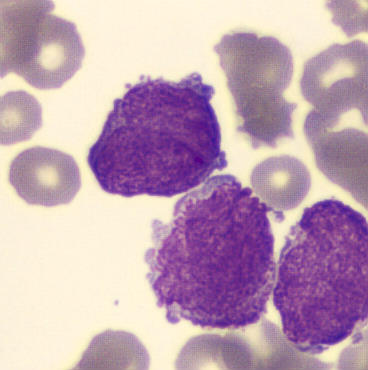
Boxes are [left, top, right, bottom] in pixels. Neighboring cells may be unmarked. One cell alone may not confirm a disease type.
Peripheral blood smear.
3 cells are marked: acute promyelocytic leukemia (AML-M3) cell (3).
Acute promyelocytic leukemia (AML-M3) cell: [85, 71, 226, 201]
Acute promyelocytic leukemia (AML-M3) cell: [144, 174, 277, 332]
Acute promyelocytic leukemia (AML-M3) cell: [265, 202, 355, 351]